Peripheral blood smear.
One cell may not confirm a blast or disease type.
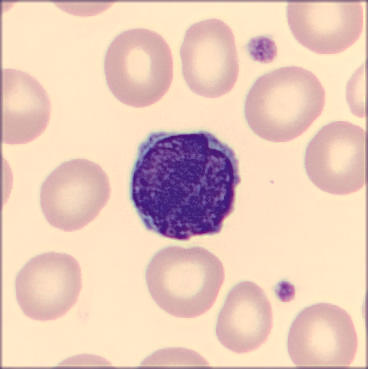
Classified as a Sézary cell.